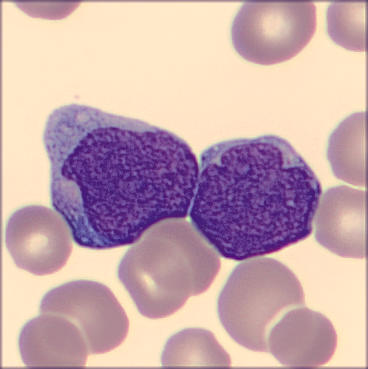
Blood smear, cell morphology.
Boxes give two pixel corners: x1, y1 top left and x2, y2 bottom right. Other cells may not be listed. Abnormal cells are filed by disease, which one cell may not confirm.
Myeloblast: x1=42 y1=101 x2=196 y2=252
Myeloblast: x1=190 y1=132 x2=321 y2=261